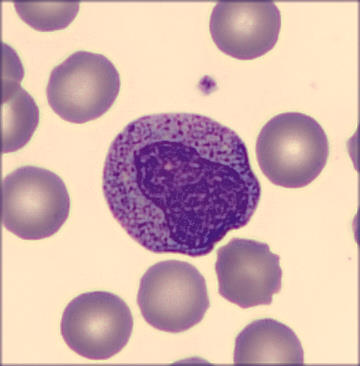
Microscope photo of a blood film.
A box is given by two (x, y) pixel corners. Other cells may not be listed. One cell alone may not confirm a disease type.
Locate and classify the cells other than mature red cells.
Myelocyte: (100, 111)-(261, 258)